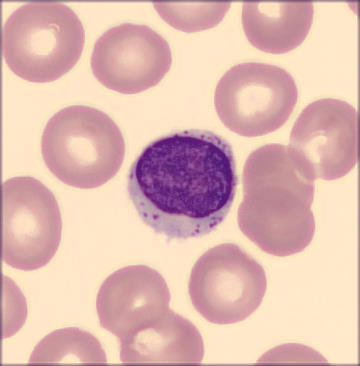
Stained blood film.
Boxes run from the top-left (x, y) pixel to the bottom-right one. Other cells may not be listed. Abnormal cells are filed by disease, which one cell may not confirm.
Large granular lymphocyte: (125, 126) to (238, 239)